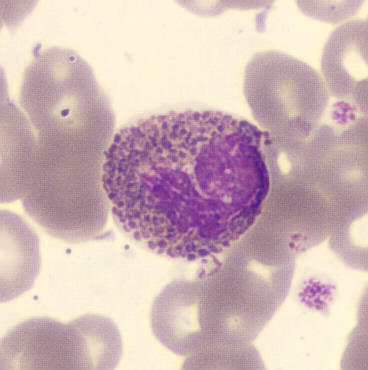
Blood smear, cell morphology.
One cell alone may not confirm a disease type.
Eosinophil.